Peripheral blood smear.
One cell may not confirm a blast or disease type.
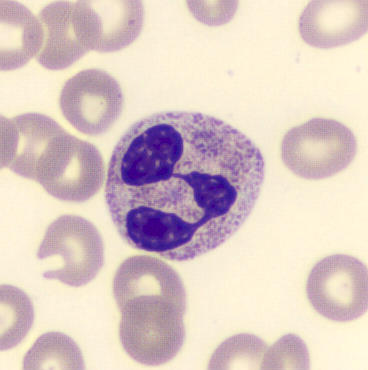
This is a neutrophil.